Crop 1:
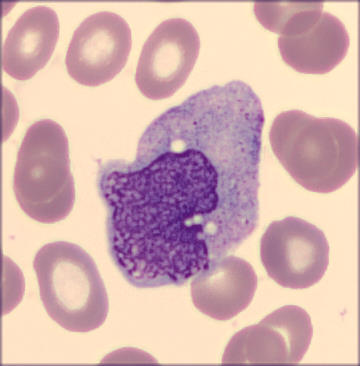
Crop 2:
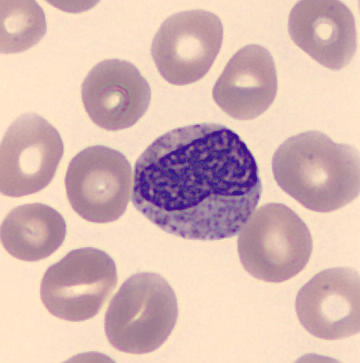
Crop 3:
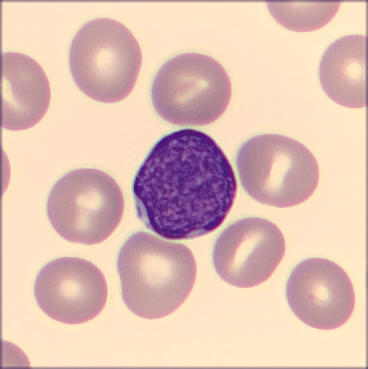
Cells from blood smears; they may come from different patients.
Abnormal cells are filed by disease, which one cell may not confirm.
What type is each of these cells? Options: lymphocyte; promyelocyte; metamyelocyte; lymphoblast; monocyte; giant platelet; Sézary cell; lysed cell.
Crop 1: monocyte
Crop 2: metamyelocyte
Crop 3: lymphoblast